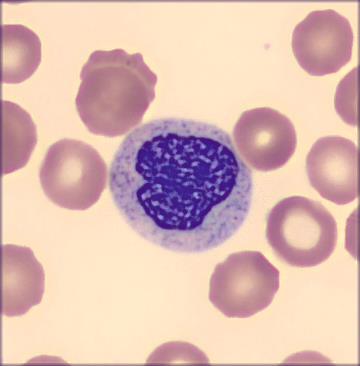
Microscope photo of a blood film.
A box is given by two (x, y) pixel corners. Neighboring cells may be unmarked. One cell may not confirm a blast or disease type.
Metamyelocyte: (107, 115)-(254, 257)